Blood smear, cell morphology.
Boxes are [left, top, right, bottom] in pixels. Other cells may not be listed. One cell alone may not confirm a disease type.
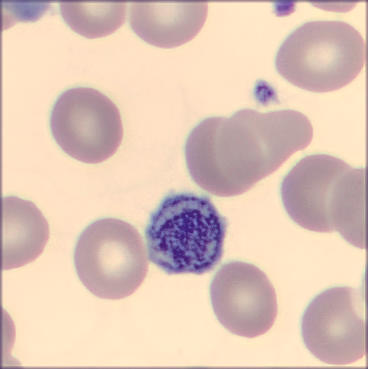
[142, 190, 227, 277]: giant platelet